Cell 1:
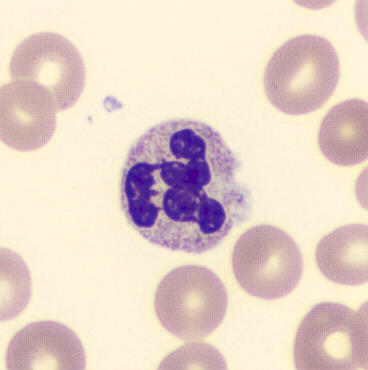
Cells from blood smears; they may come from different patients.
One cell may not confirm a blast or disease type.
Neutrophil.
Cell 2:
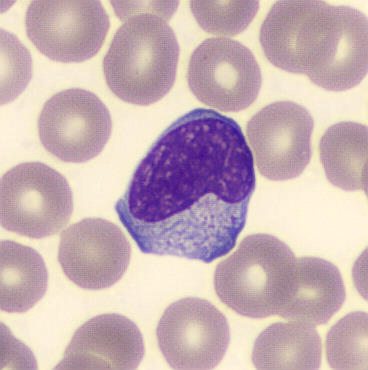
Hyperbasophilic/activated lymphocyte.
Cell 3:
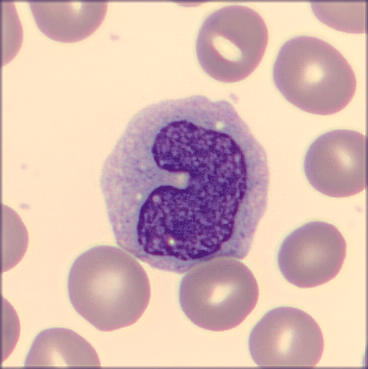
Monocyte.